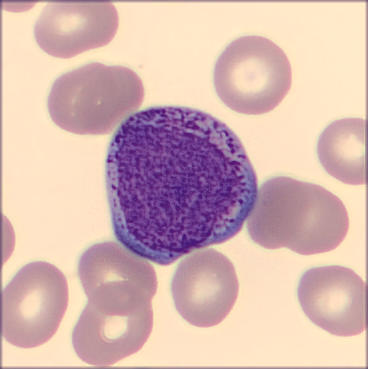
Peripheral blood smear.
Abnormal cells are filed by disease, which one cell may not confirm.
The cell is a myeloblast.